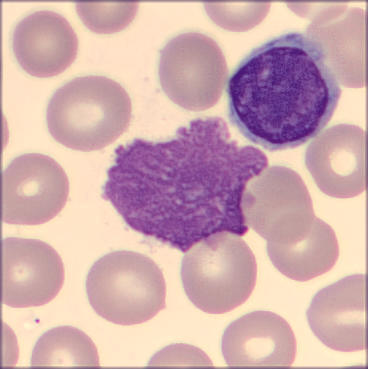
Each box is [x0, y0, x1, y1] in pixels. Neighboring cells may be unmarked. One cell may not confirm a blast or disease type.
Microscope photo of a blood film.
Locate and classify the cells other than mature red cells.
Lysed cell: [102, 116, 262, 253]
Marginal zone lymphoma cell: [209, 34, 335, 135]